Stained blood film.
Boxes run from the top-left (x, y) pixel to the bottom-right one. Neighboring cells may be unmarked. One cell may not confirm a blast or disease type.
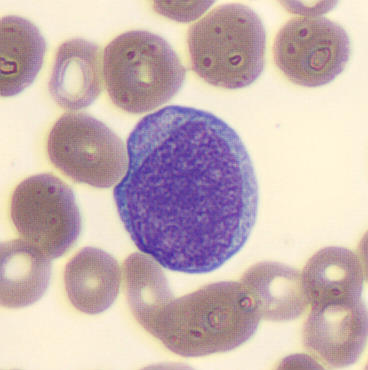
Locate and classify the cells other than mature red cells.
Undifferentiated blast: (110, 102) to (263, 276)